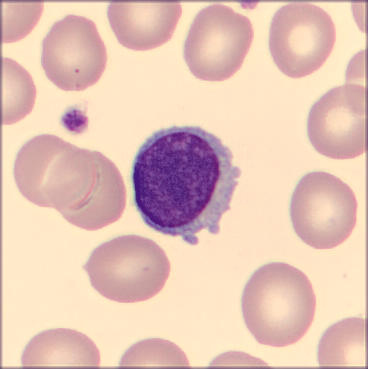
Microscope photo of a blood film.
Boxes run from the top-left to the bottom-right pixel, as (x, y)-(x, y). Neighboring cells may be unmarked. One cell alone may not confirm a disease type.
Lymphocyte: (130, 123)-(239, 243)